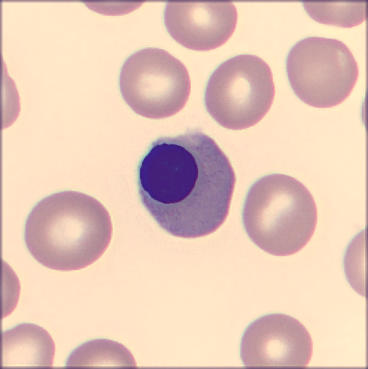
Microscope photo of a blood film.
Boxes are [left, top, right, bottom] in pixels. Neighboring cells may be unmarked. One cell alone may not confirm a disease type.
[135, 129, 235, 238]: erythroblast